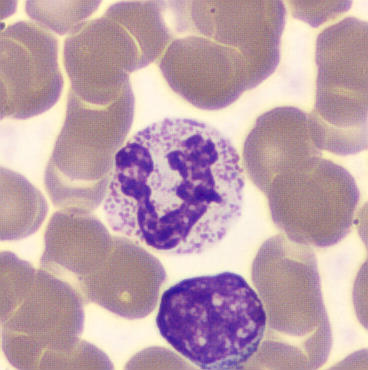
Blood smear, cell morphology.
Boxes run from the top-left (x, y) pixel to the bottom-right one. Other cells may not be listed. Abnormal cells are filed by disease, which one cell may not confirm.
(112, 113) to (259, 262): neutrophil